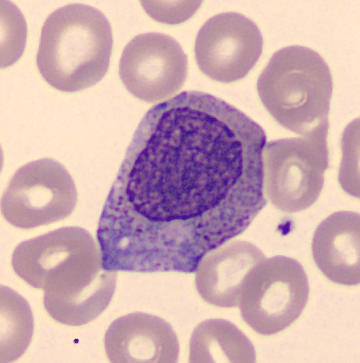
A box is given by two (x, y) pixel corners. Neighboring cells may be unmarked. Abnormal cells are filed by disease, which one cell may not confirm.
Peripheral blood smear.
Promyelocyte: (93, 87)-(269, 273)